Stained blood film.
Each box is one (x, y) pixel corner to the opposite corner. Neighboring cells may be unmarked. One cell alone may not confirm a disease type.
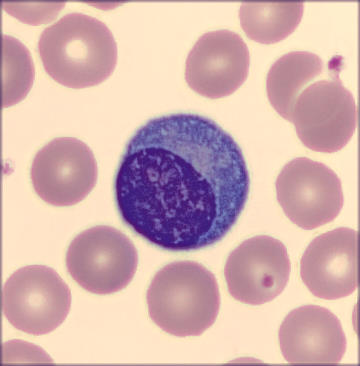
Hyperbasophilic/activated lymphocyte: (111, 109) to (251, 254)